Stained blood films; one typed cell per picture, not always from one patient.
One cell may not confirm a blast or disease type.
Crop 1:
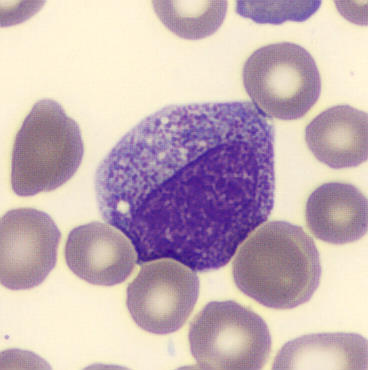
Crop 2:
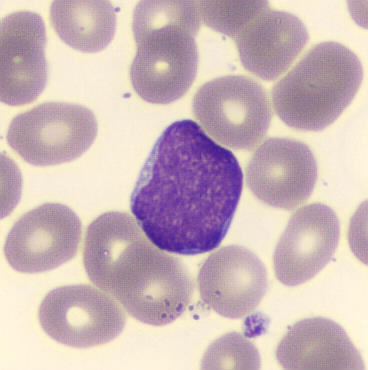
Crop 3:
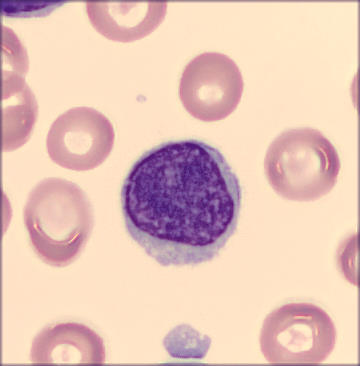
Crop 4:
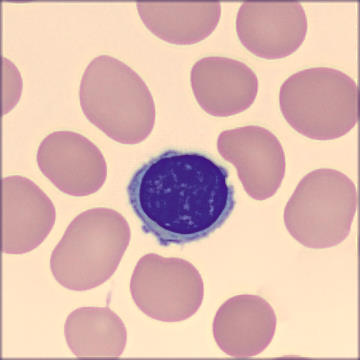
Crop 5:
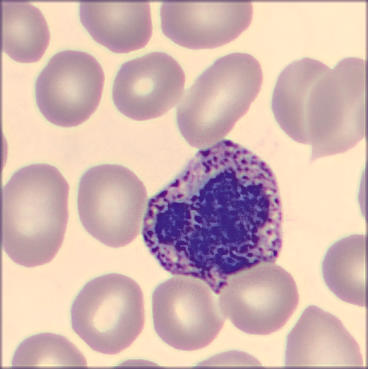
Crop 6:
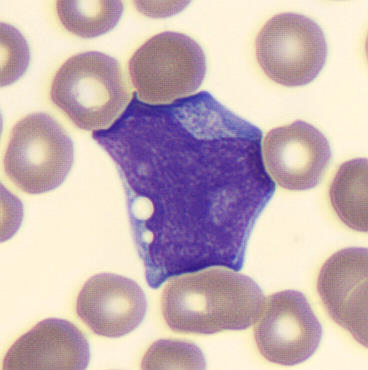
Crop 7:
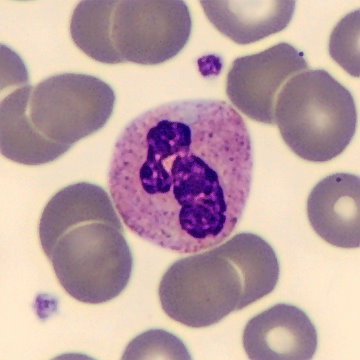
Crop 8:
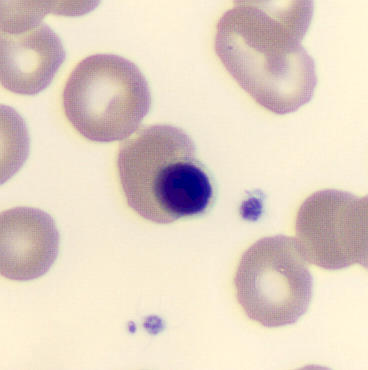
Crop 1: promyelocyte
Crop 2: undifferentiated blast
Crop 3: chronic lymphocytic leukemia cell
Crop 4: chronic lymphocytic leukemia cell
Crop 5: basophil
Crop 6: undifferentiated blast
Crop 7: neutrophil
Crop 8: erythroblast